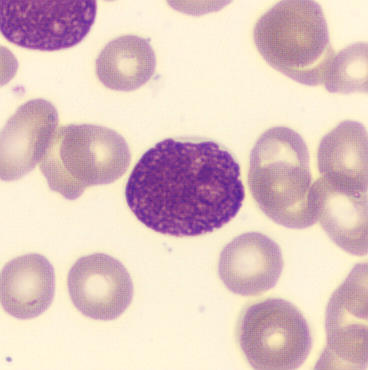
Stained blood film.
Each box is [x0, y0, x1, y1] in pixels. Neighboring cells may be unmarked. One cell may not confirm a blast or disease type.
Lymphoblast: [120, 121, 241, 229]